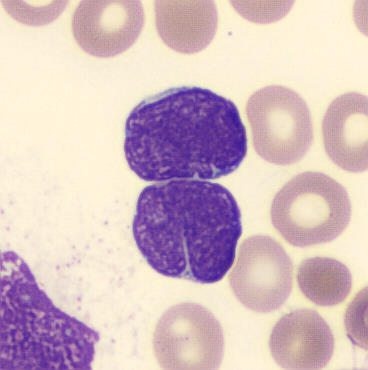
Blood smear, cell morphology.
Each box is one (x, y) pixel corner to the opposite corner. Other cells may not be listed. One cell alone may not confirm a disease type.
Mantle cell lymphoma cell: (122, 81) to (248, 184)
Mantle cell lymphoma cell: (128, 177) to (244, 285)